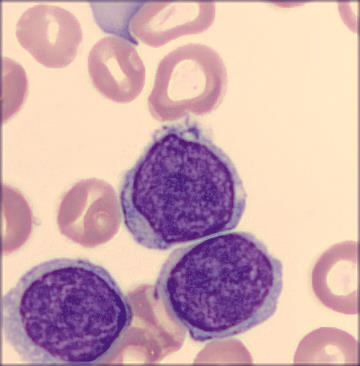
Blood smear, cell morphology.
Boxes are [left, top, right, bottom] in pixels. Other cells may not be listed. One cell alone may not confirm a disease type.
3 cells are marked: chronic lymphocytic leukemia cell (3).
Chronic lymphocytic leukemia cell: [3, 254, 132, 365]
Chronic lymphocytic leukemia cell: [119, 121, 247, 254]
Chronic lymphocytic leukemia cell: [157, 230, 285, 342]